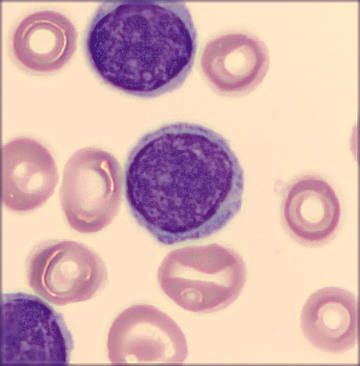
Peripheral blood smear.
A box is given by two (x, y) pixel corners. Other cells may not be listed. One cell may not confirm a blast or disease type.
Chronic lymphocytic leukemia cell: (84, 0)-(198, 100)
Chronic lymphocytic leukemia cell: (122, 119)-(245, 247)